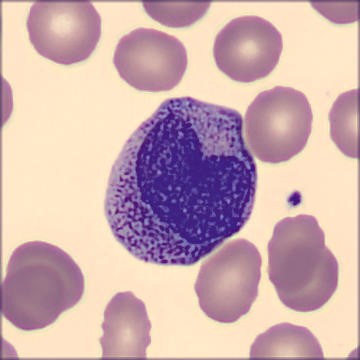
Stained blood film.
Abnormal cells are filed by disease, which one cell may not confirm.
Acute promyelocytic leukemia (AML-M3) cell.